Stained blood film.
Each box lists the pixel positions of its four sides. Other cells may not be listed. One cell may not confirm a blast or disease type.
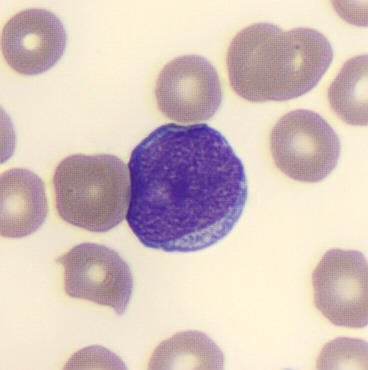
Undifferentiated blast: left=122, top=119, right=252, bottom=256